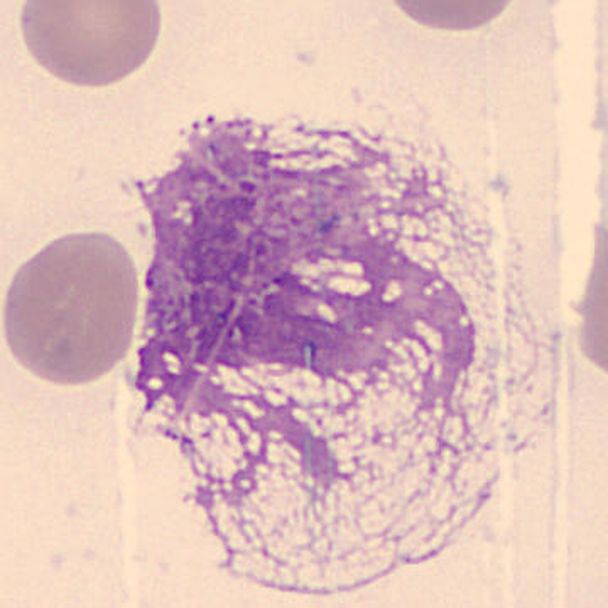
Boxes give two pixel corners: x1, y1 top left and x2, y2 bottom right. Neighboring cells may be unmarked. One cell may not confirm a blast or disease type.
Microscope photo of a blood film.
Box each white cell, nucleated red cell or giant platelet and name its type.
Lysed cell: x1=137 y1=94 x2=529 y2=600